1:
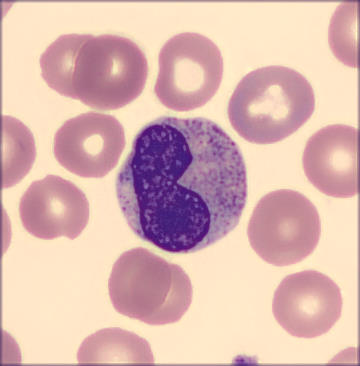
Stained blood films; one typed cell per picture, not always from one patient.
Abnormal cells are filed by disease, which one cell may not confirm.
Metamyelocyte.
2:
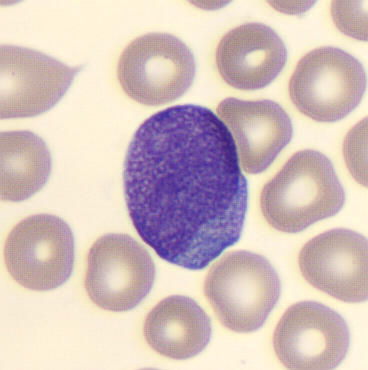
Myeloblast.